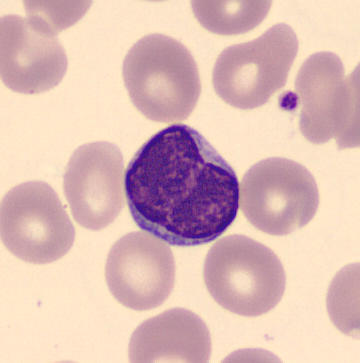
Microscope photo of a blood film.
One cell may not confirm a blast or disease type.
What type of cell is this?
Chronic lymphocytic leukemia cell.